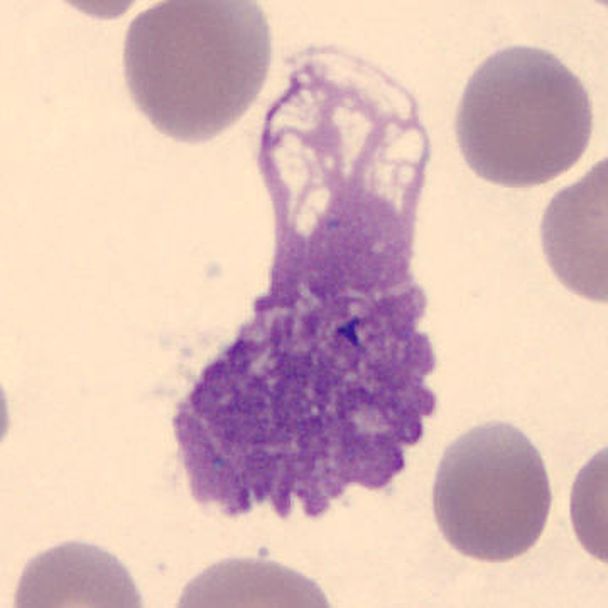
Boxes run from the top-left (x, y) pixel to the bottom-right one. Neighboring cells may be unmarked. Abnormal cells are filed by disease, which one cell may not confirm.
Microscope photo of a blood film.
Lysed cell: (144, 249) to (468, 481)